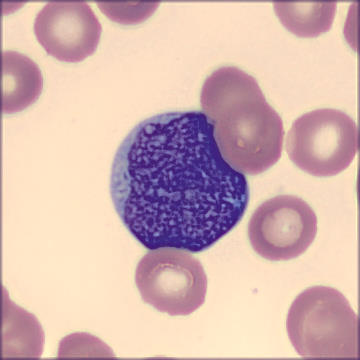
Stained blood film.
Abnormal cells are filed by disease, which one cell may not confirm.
This is an undifferentiated blast.